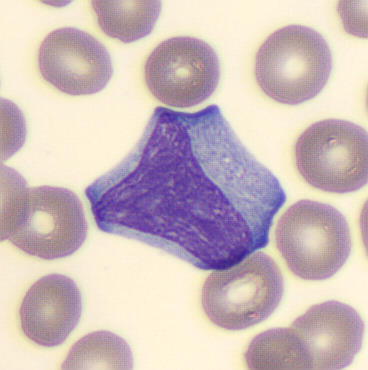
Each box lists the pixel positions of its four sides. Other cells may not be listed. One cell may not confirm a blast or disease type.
Blood smear, cell morphology.
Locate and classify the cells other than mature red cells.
Hyperbasophilic/activated lymphocyte: left=83, top=99, right=287, bottom=274